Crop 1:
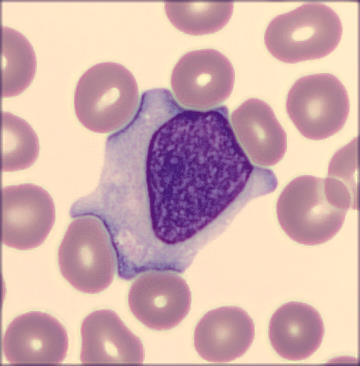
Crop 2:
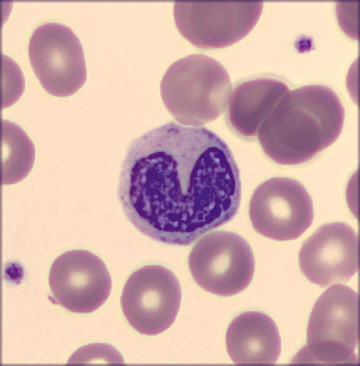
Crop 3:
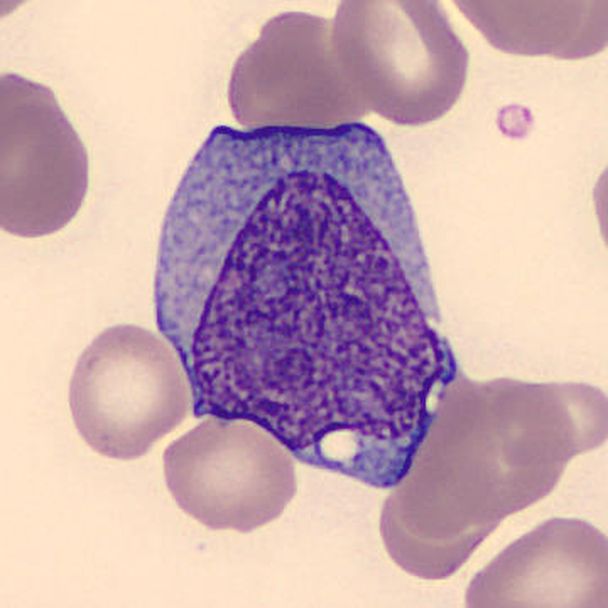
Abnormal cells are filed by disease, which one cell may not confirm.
Separate pictures from peripheral blood smears.
Crop 1: hyperbasophilic/activated lymphocyte
Crop 2: neutrophil
Crop 3: myeloblast